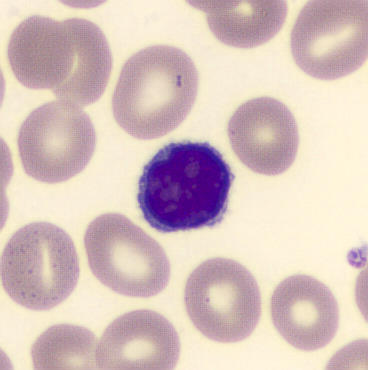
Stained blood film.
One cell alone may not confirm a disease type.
The cell is a lymphocyte.